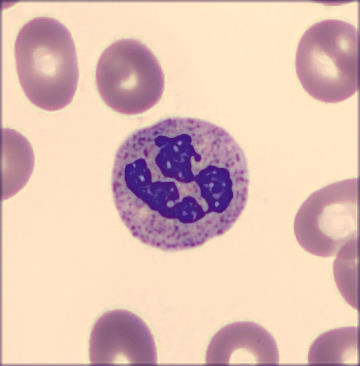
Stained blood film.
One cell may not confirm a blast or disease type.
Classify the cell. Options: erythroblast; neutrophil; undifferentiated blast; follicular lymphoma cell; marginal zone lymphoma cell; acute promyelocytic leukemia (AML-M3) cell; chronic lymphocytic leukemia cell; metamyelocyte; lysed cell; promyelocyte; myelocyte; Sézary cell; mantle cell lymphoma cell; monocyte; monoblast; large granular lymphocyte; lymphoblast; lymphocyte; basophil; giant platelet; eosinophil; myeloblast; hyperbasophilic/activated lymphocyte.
The cell is a neutrophil.